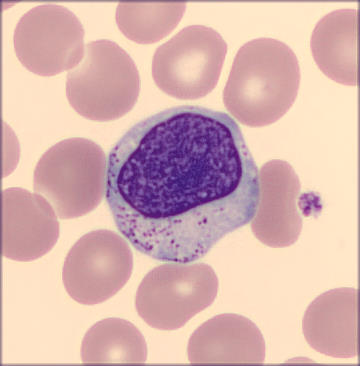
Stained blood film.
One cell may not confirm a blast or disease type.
Large granular lymphocyte.